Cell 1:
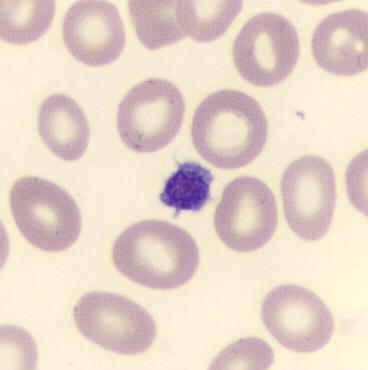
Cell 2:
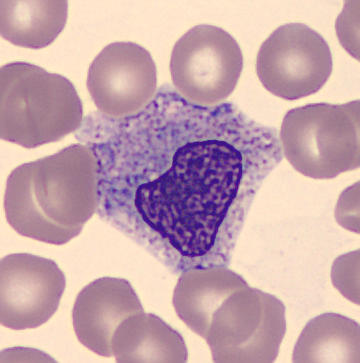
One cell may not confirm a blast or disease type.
Stained blood films; one typed cell per picture, not always from one patient.
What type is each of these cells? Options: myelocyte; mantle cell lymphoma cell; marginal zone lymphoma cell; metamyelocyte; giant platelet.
Cell 1: giant platelet
Cell 2: metamyelocyte